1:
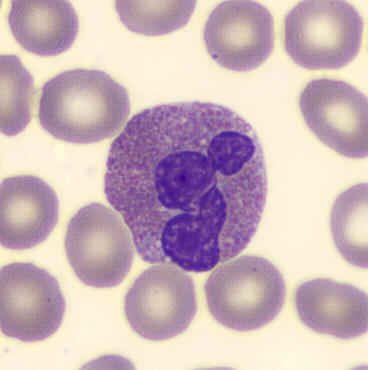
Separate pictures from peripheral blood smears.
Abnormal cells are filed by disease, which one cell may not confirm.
Eosinophil.
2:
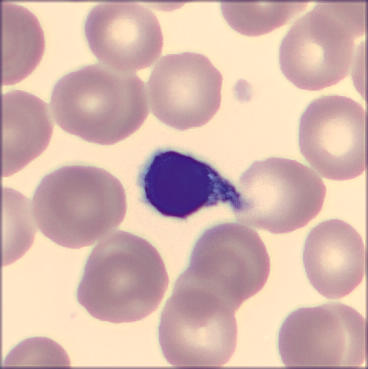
Lymphocyte.
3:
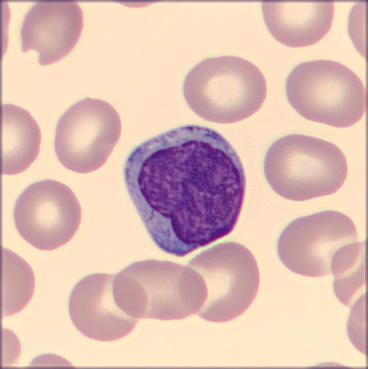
Lymphocyte.
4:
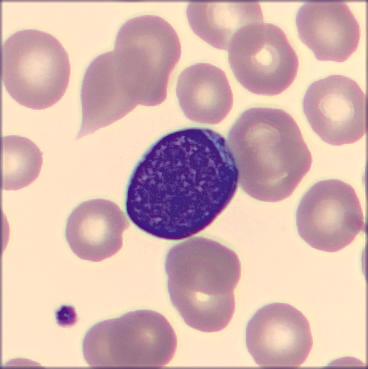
Lymphoblast.
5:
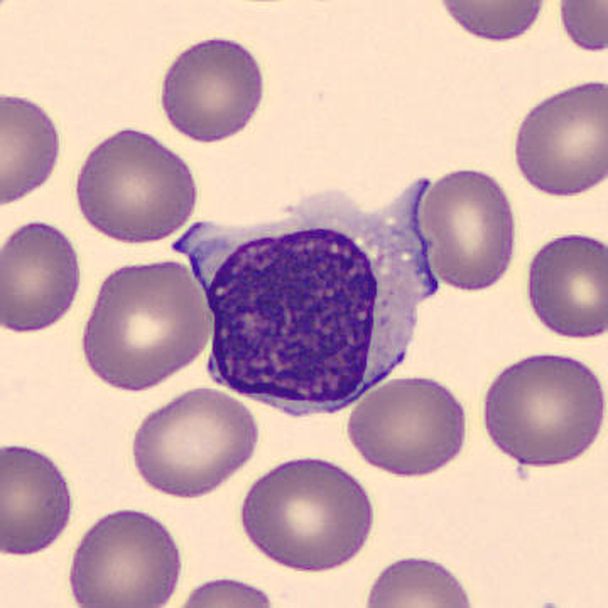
Marginal zone lymphoma cell.
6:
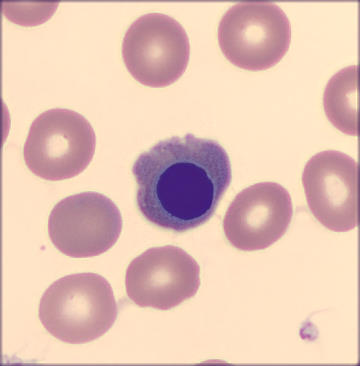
Erythroblast.